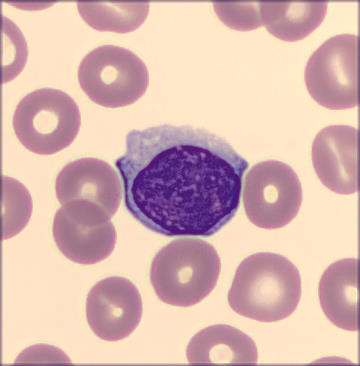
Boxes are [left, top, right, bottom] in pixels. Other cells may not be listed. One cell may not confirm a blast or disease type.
Microscope photo of a blood film.
[117, 121, 247, 239]: lymphocyte